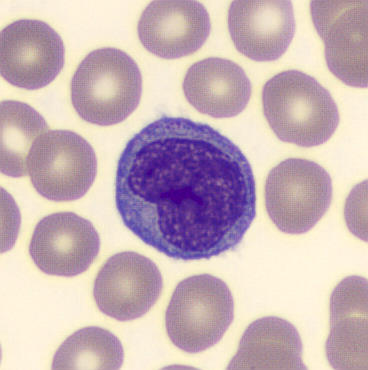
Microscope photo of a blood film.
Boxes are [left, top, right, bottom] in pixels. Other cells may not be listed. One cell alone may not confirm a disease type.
[111, 113, 260, 263]: monocyte